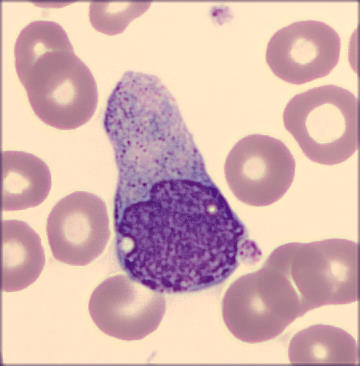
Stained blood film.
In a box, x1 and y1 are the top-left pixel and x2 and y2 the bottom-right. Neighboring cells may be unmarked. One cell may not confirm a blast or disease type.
x1=104 y1=67 x2=246 y2=299: monocyte